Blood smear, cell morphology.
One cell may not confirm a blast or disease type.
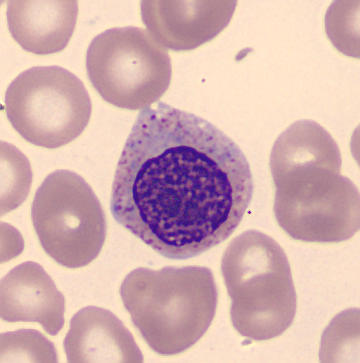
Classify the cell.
Myelocyte.